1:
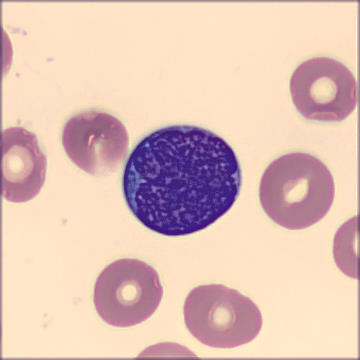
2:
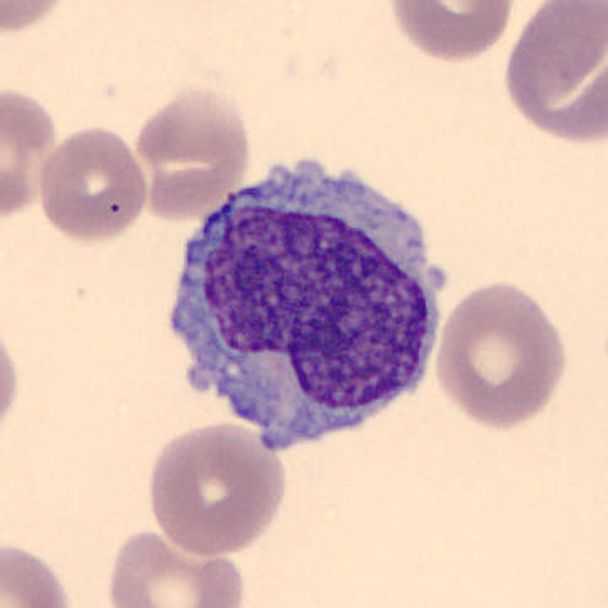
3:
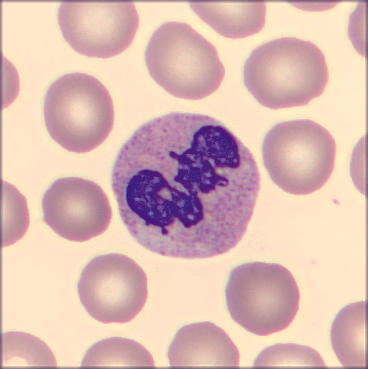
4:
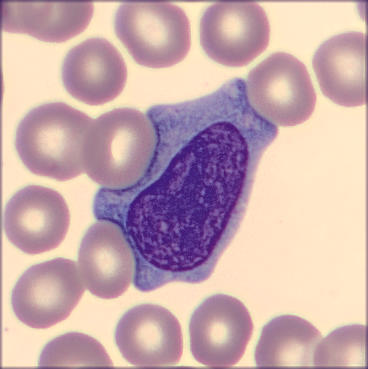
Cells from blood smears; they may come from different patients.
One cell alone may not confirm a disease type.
1: lymphoblast
2: monoblast
3: neutrophil
4: hyperbasophilic/activated lymphocyte